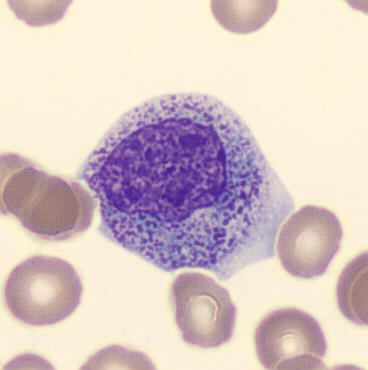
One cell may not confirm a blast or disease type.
Microscope photo of a blood film.
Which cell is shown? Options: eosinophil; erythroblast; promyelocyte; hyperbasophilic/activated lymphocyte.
This is a promyelocyte.